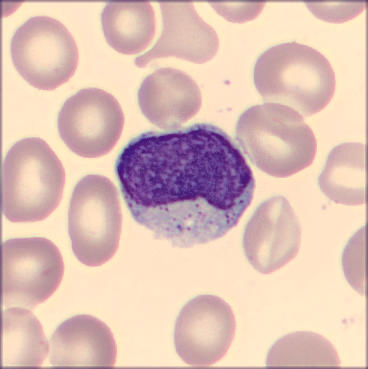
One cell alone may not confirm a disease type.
Stained blood film.
Large granular lymphocyte.